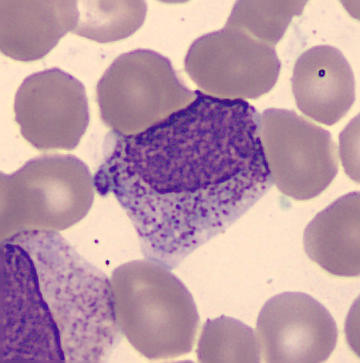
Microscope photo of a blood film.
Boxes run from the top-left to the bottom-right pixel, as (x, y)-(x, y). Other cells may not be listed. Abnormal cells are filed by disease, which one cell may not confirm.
(95, 88)-(274, 266): myelocyte